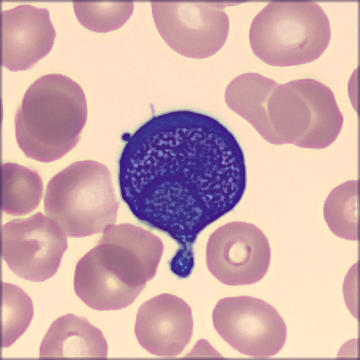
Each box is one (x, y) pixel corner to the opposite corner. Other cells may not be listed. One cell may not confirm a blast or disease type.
Stained blood film.
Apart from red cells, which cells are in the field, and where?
Lymphoblast: (117, 106) to (249, 243)